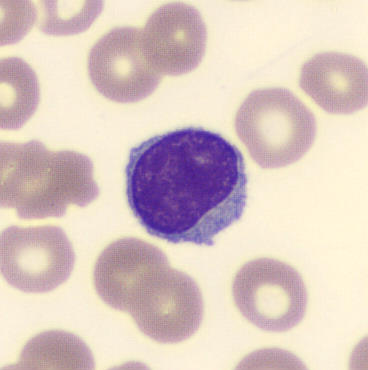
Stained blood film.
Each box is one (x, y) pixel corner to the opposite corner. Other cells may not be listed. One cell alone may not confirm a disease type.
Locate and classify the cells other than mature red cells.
Marginal zone lymphoma cell: (123, 122) to (250, 248)